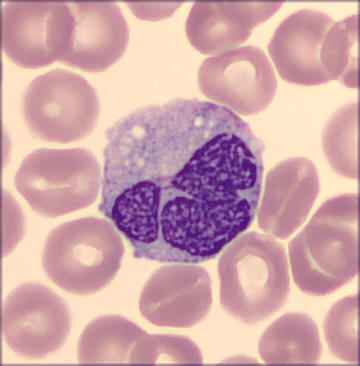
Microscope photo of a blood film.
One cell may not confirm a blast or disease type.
The cell is a monocyte.